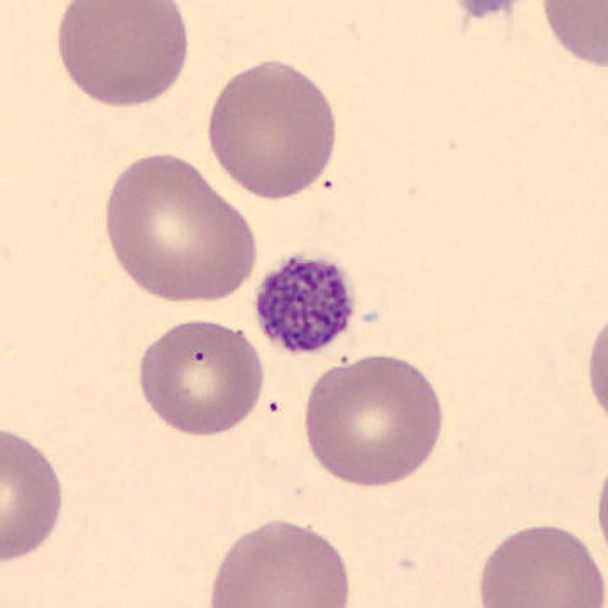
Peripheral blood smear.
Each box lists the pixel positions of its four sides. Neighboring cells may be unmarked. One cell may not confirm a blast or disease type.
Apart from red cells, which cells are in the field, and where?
Giant platelet: left=250, top=240, right=374, bottom=360